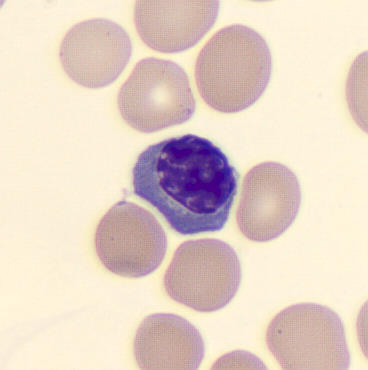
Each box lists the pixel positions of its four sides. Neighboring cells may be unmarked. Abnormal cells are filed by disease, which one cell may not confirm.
Microscope photo of a blood film.
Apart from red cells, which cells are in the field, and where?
Erythroblast: left=130, top=130, right=241, bottom=236